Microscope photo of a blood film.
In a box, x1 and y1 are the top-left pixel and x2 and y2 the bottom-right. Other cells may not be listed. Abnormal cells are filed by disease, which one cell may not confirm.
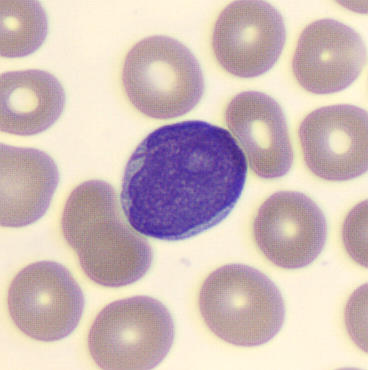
Myeloblast: x1=119 y1=116 x2=248 y2=243